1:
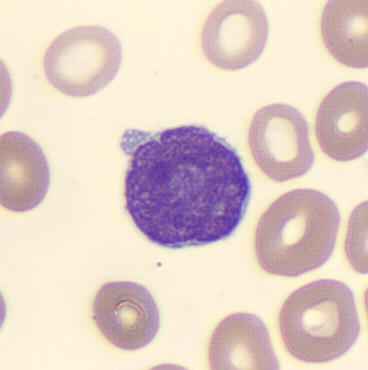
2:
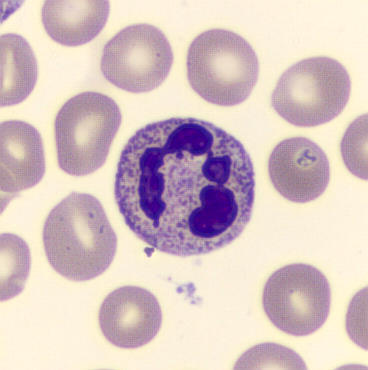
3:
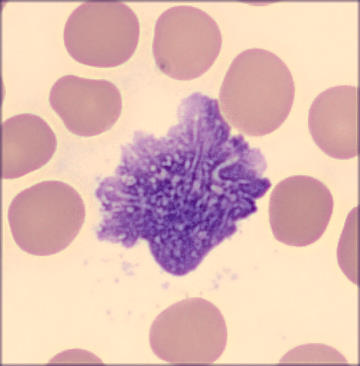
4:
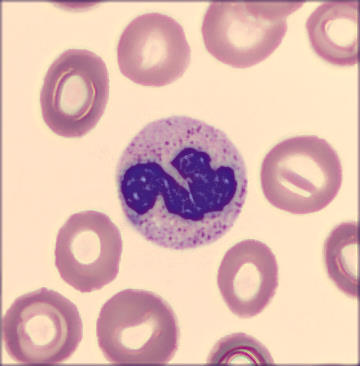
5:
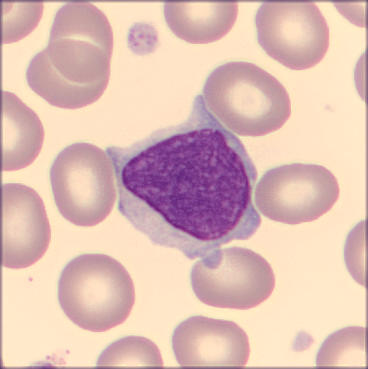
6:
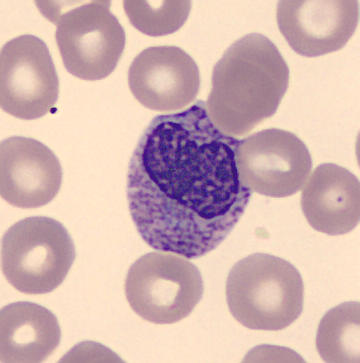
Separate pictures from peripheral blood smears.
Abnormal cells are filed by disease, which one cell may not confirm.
1: mantle cell lymphoma cell
2: neutrophil
3: lysed cell
4: neutrophil
5: hyperbasophilic/activated lymphocyte
6: myelocyte